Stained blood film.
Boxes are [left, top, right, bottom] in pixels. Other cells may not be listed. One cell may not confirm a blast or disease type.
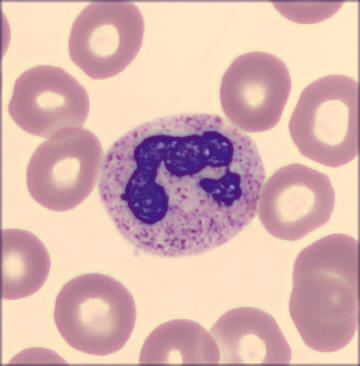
[97, 111, 265, 259]: neutrophil